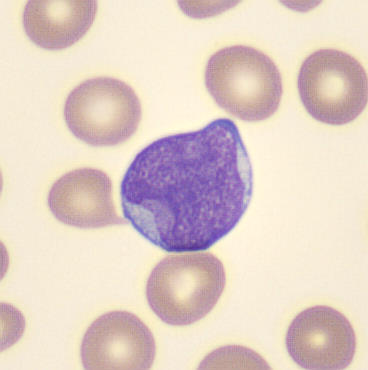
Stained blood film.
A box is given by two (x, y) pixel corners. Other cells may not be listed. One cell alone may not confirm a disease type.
Undifferentiated blast: (116, 115)-(258, 255)